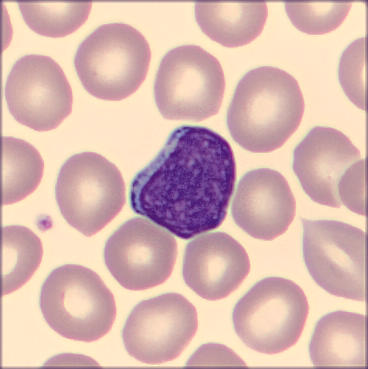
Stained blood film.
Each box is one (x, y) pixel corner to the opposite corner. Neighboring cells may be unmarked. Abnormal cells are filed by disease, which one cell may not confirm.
(128, 122) to (238, 240): chronic lymphocytic leukemia cell